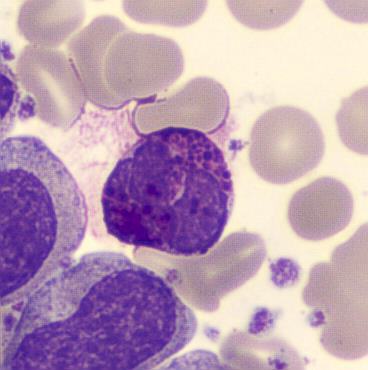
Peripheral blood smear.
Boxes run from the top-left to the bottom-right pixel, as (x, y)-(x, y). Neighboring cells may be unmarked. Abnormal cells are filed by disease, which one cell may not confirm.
(100, 125)-(238, 261): basophil